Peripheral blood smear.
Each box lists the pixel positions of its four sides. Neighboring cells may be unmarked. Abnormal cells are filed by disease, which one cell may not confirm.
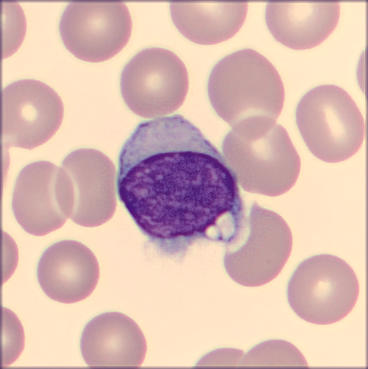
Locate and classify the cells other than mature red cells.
Chronic lymphocytic leukemia cell: left=113, top=114, right=243, bottom=258